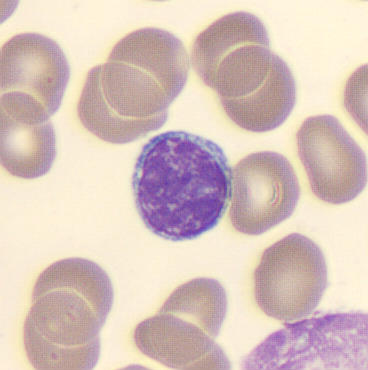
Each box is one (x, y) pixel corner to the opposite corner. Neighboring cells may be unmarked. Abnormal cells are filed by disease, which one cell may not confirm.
Microscope photo of a blood film.
Chronic lymphocytic leukemia cell: (130, 126) to (232, 243)
Chronic lymphocytic leukemia cell: (234, 306) to (367, 369)